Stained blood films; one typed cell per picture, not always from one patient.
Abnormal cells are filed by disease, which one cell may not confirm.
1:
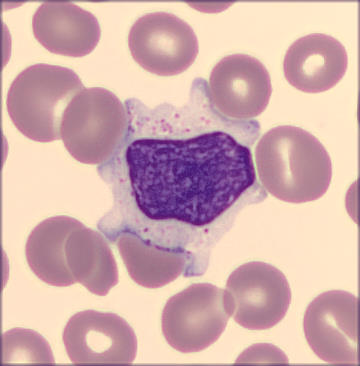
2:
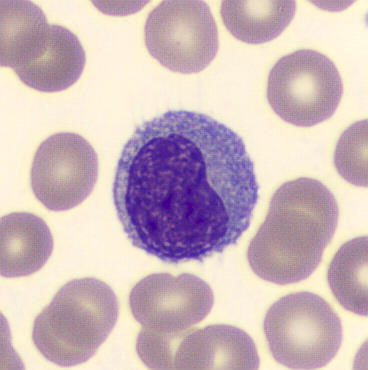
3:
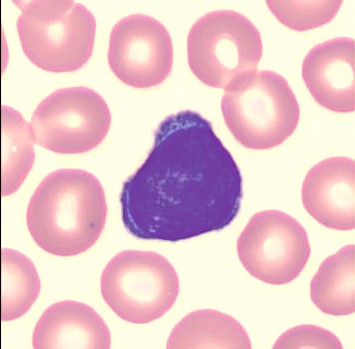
1: large granular lymphocyte
2: monocyte
3: Sézary cell